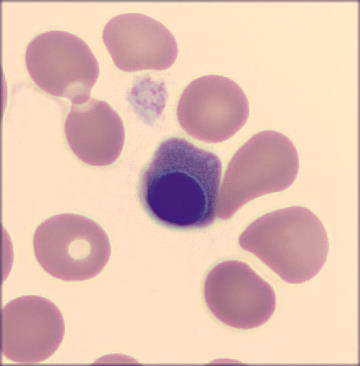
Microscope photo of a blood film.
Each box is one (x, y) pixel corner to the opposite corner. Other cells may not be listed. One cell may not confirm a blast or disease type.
Erythroblast: (138, 138) to (222, 230)